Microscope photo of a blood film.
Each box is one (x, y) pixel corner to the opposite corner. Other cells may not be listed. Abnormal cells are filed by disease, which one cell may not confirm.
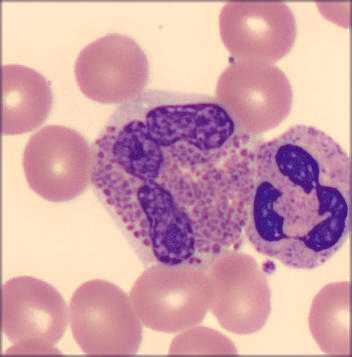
Eosinophil: (90, 86) to (253, 271)
Eosinophil: (246, 122) to (349, 269)